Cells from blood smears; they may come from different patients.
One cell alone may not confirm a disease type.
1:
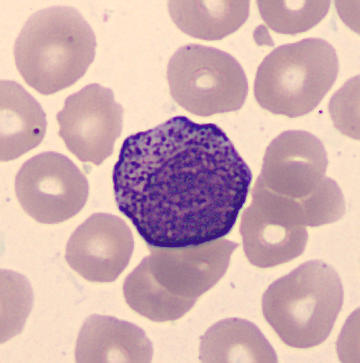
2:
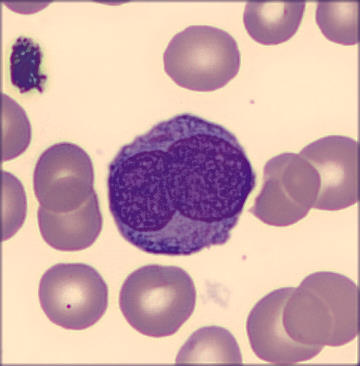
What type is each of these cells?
1: promyelocyte
2: acute promyelocytic leukemia (AML-M3) cell